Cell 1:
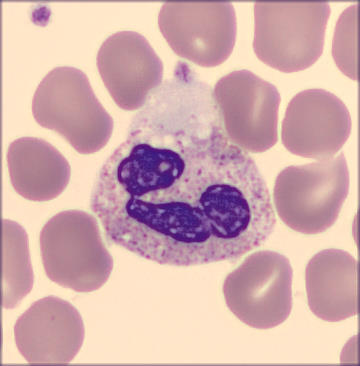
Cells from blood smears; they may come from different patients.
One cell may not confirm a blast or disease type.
Neutrophil.
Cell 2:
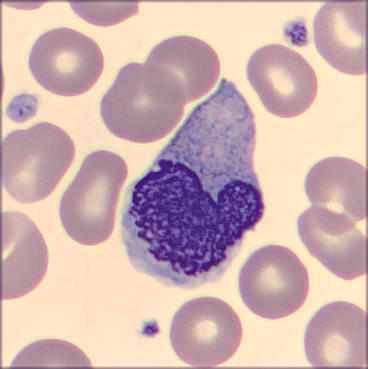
Monocyte.
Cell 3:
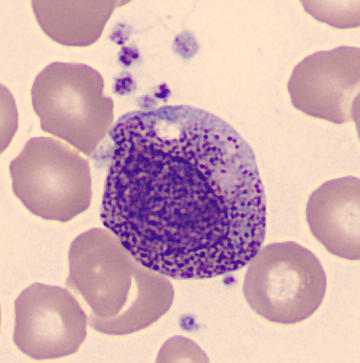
Promyelocyte.
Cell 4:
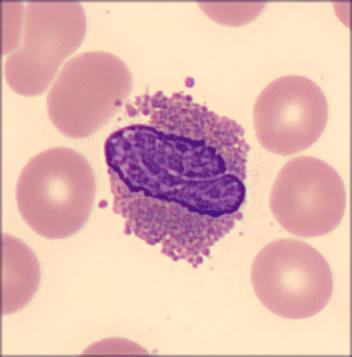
Eosinophil.
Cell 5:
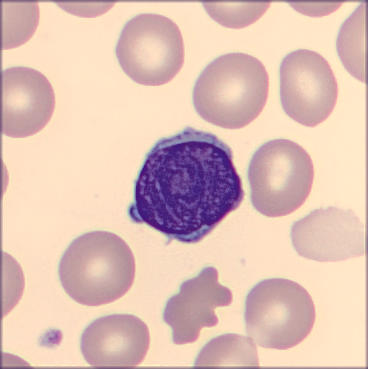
Sézary cell.
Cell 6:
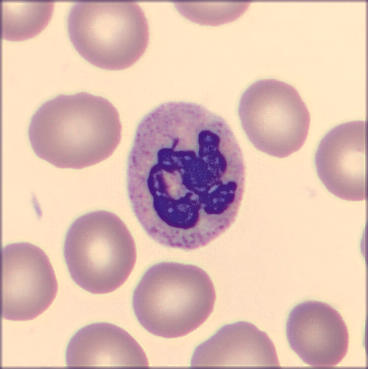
Neutrophil.
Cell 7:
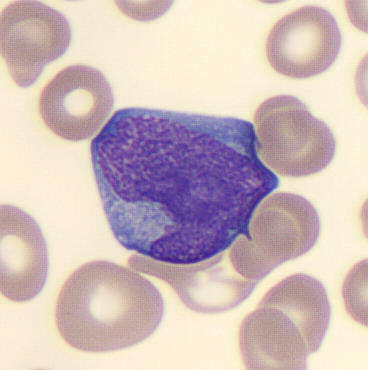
Undifferentiated blast.
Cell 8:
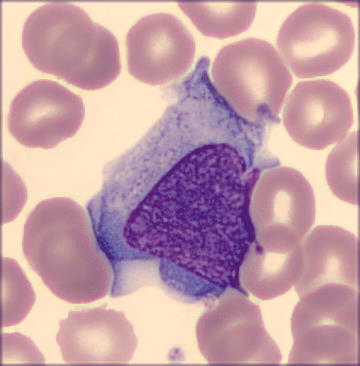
Hyperbasophilic/activated lymphocyte.